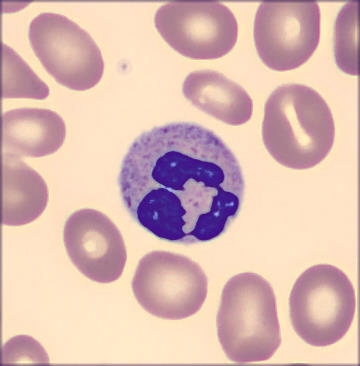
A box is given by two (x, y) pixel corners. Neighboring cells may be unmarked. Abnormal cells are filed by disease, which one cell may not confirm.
Microscope photo of a blood film.
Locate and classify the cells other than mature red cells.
Neutrophil: (117, 120)-(246, 245)